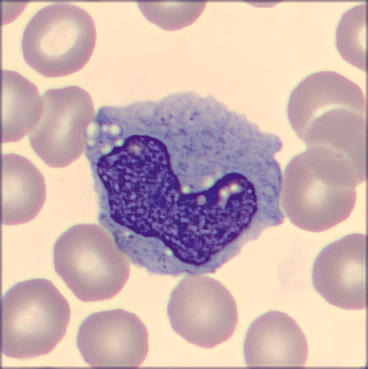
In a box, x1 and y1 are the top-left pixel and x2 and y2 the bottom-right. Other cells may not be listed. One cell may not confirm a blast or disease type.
Stained blood film.
Monocyte: x1=85 y1=89 x2=286 y2=280